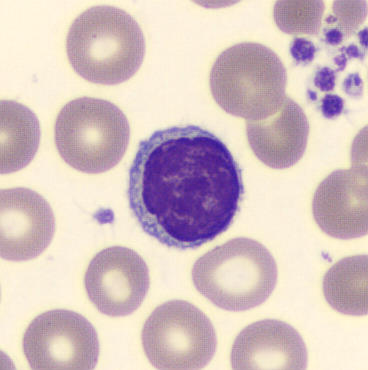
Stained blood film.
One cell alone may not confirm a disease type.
Classified as a chronic lymphocytic leukemia cell.